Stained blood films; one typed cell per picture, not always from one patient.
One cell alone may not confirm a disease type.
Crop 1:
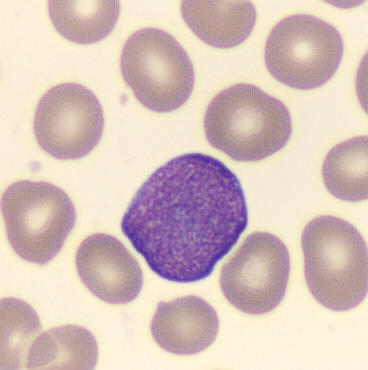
Undifferentiated blast.
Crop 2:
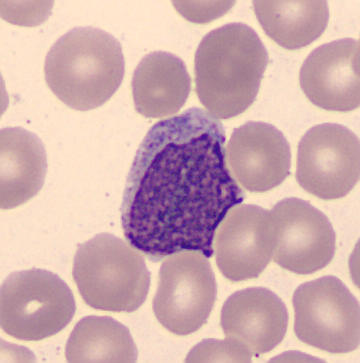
Myelocyte.
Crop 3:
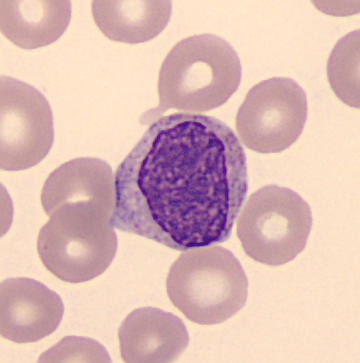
Myelocyte.